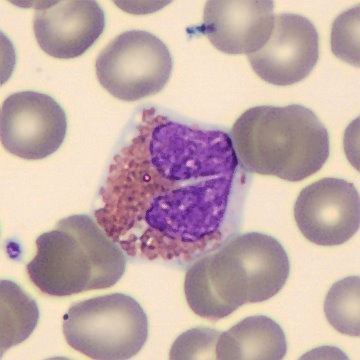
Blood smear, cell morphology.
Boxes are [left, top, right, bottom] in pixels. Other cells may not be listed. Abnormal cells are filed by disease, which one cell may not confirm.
Eosinophil: [92, 102, 253, 269]